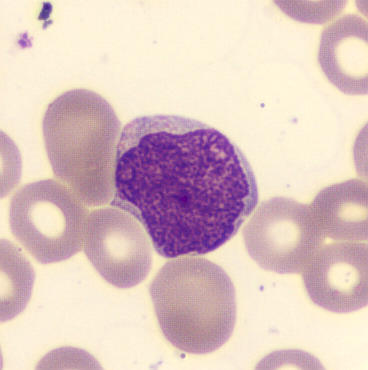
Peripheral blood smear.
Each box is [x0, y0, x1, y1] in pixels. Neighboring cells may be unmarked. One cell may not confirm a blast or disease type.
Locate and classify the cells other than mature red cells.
Myeloblast: [110, 108, 259, 258]